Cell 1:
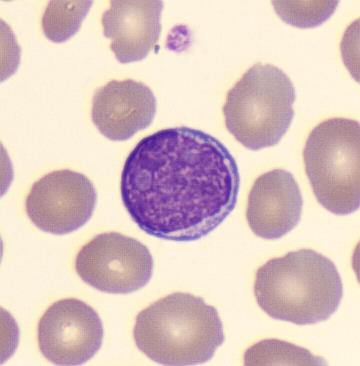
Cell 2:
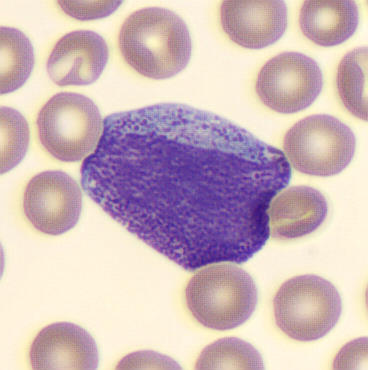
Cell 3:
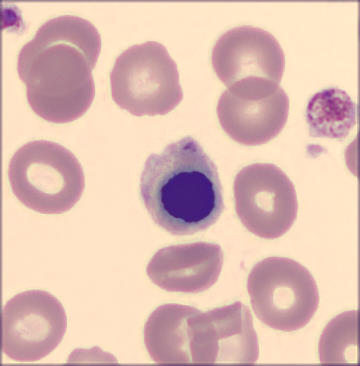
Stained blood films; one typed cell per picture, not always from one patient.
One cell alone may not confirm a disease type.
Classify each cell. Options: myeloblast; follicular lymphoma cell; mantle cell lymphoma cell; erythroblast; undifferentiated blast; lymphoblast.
Cell 1: mantle cell lymphoma cell
Cell 2: myeloblast
Cell 3: erythroblast